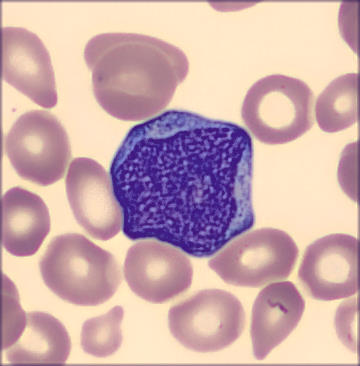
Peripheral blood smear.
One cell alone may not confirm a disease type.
This is an undifferentiated blast.